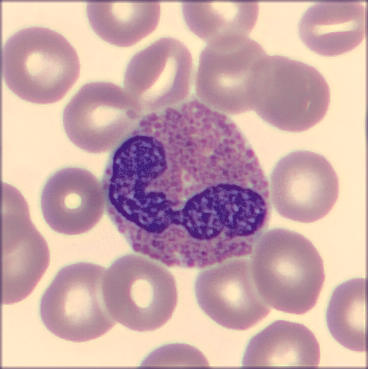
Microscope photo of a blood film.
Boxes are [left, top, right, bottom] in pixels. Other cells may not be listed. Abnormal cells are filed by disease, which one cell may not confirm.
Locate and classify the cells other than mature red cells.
Eosinophil: [98, 101, 272, 271]